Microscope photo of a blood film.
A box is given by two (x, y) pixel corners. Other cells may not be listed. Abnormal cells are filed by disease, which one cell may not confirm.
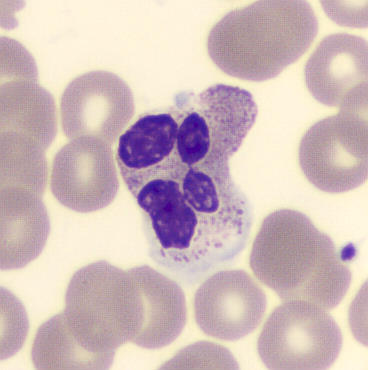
(115, 82)-(259, 280): neutrophil